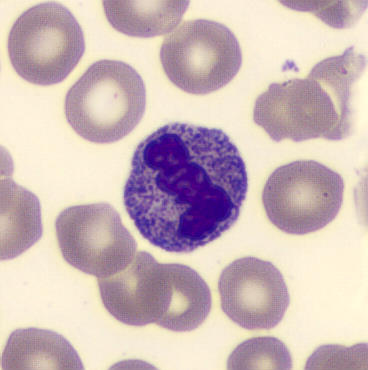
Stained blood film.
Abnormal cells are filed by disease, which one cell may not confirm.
The cell is a neutrophil.